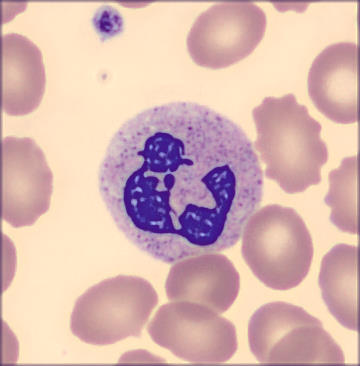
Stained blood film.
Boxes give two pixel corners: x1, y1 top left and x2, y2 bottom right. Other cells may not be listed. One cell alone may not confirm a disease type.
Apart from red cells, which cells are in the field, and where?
Neutrophil: x1=95 y1=97 x2=261 y2=266